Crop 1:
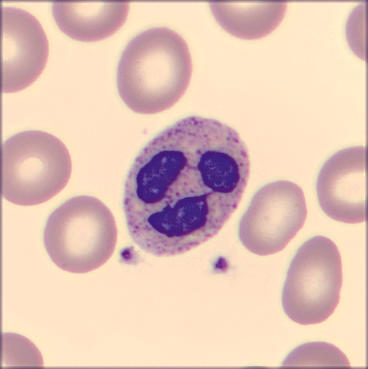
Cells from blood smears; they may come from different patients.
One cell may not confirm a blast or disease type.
Neutrophil.
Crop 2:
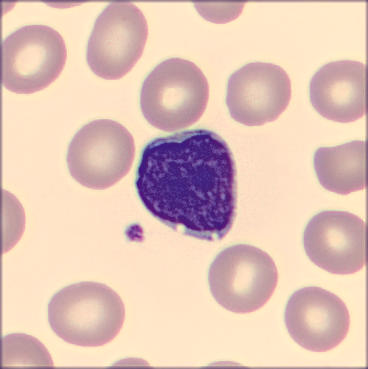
Chronic lymphocytic leukemia cell.